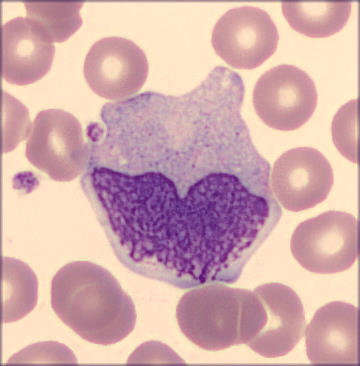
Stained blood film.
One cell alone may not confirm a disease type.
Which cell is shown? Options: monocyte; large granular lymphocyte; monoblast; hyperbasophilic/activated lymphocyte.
This is a monocyte.